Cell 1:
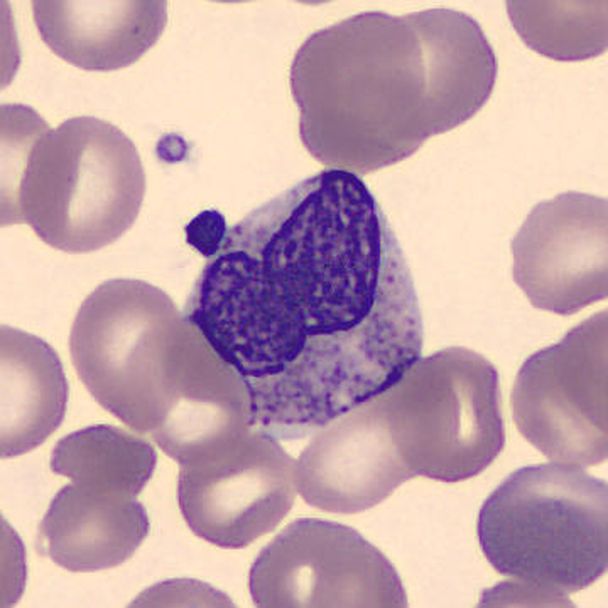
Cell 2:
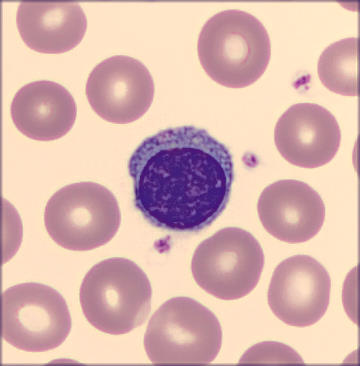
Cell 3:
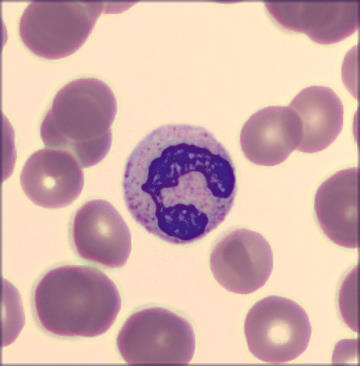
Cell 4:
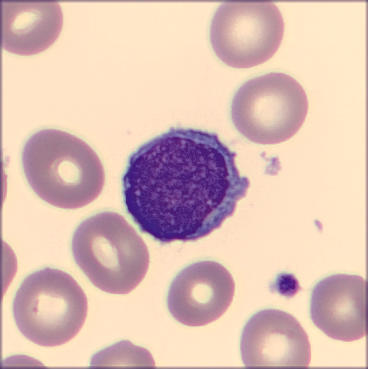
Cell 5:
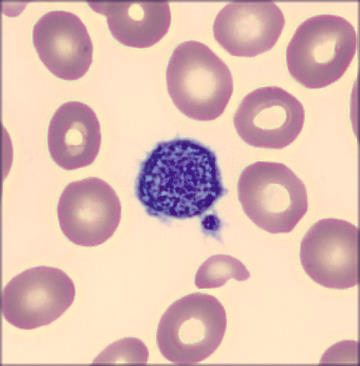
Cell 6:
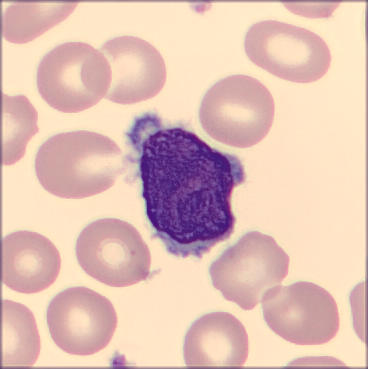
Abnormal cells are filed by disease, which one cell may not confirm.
Cells from blood smears; they may come from different patients.
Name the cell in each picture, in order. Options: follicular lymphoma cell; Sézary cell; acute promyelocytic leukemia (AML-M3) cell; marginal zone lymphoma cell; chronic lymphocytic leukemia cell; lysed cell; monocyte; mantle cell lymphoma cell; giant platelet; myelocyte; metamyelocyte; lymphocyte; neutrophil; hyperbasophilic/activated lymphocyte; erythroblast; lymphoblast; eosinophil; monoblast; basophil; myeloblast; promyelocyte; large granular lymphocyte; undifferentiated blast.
Cell 1: metamyelocyte
Cell 2: lymphocyte
Cell 3: neutrophil
Cell 4: lymphocyte
Cell 5: giant platelet
Cell 6: Sézary cell